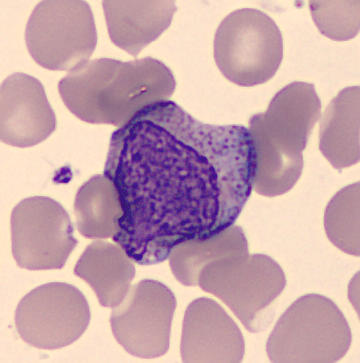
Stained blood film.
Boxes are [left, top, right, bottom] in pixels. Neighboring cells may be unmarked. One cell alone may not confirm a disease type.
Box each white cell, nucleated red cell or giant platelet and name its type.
Myelocyte: [102, 100, 258, 266]